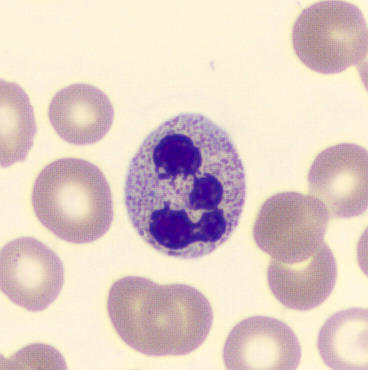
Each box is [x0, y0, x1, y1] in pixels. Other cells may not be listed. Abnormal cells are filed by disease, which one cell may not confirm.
Blood smear, cell morphology.
Neutrophil: [122, 111, 250, 262]